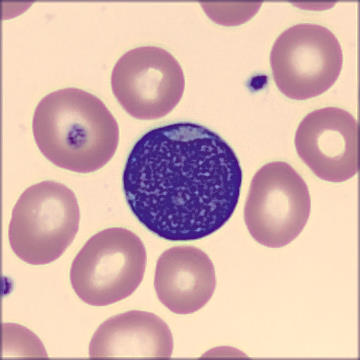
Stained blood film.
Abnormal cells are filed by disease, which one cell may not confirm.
This is an undifferentiated blast.